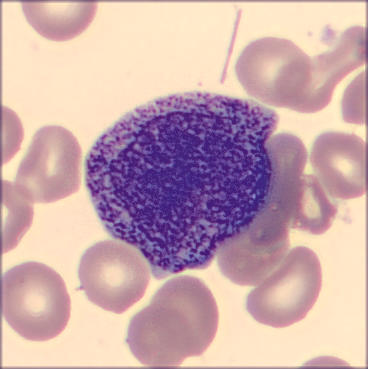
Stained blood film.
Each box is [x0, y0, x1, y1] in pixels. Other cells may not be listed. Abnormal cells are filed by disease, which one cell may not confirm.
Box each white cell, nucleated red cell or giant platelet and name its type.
Myelocyte: [84, 88, 285, 277]